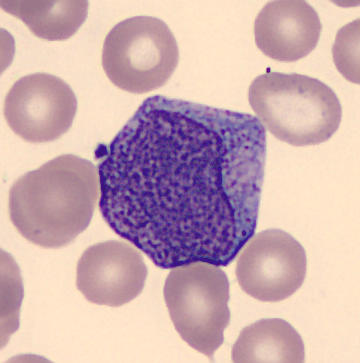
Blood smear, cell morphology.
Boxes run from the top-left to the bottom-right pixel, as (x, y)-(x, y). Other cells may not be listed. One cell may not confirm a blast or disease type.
Promyelocyte: (94, 93)-(265, 272)